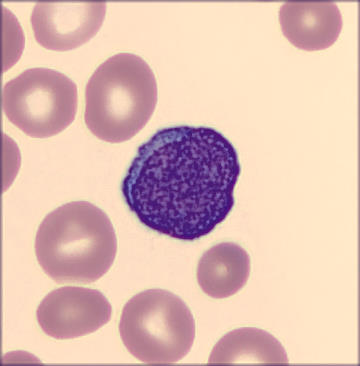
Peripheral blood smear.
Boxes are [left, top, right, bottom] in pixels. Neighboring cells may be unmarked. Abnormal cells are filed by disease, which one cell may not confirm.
Lymphoblast: [121, 123, 240, 242]